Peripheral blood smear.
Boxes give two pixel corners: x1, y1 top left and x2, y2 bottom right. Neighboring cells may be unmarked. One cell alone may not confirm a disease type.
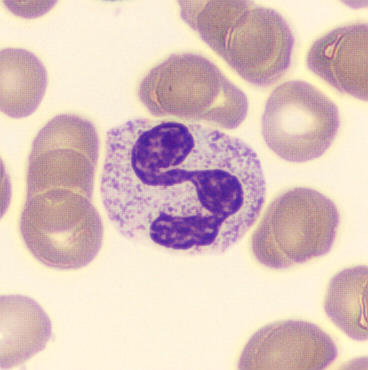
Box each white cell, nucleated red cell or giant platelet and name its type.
Neutrophil: x1=96 y1=113 x2=266 y2=259